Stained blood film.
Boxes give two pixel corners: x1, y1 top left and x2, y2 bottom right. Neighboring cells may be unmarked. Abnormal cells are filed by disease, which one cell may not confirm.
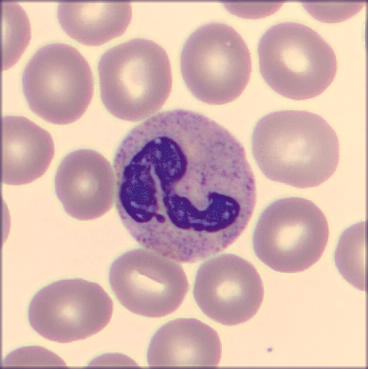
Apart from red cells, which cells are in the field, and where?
Neutrophil: x1=111 y1=109 x2=256 y2=264